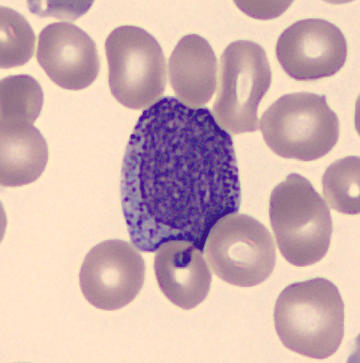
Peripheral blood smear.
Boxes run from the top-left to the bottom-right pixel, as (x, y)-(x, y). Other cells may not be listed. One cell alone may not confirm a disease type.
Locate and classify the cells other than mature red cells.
Large granular lymphocyte: (116, 96)-(241, 256)